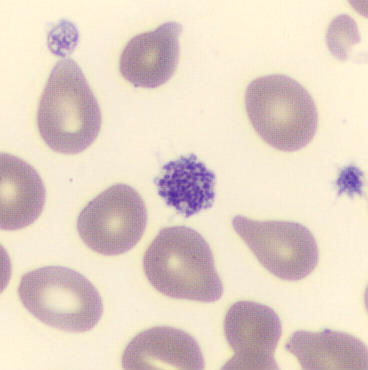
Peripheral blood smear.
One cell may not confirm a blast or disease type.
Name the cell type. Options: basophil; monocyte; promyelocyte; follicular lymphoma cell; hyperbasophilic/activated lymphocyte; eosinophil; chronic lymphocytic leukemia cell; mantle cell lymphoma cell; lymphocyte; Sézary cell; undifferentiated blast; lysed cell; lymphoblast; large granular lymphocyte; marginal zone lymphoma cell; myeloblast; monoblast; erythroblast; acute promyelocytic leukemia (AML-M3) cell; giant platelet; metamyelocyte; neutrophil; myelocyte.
The cell is a giant platelet.